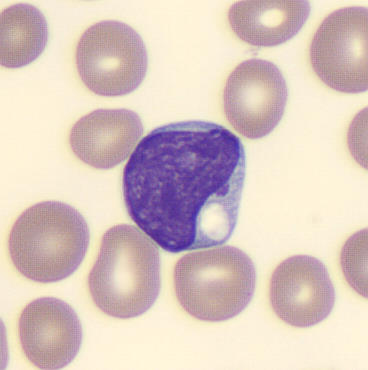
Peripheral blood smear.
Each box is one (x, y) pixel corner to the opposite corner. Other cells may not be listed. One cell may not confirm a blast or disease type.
Chronic lymphocytic leukemia cell: (120, 116) to (252, 254)